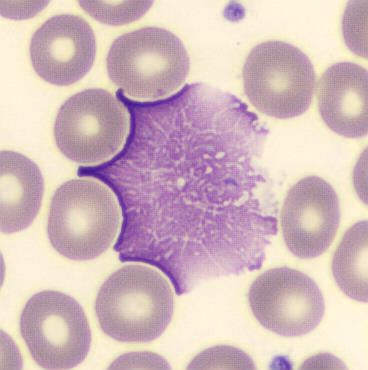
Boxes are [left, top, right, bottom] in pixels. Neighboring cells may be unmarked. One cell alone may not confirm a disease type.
Peripheral blood smear.
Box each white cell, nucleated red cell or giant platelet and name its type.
Lysed cell: [97, 82, 276, 296]